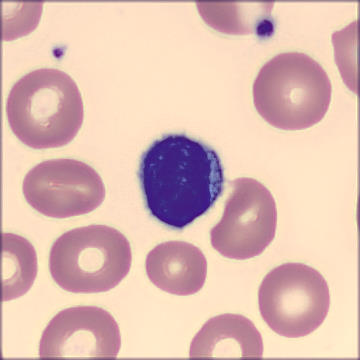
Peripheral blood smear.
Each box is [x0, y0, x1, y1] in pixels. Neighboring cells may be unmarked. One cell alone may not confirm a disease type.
[137, 131, 226, 229]: chronic lymphocytic leukemia cell